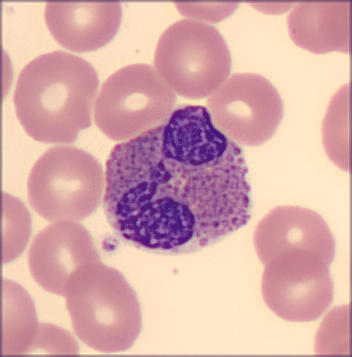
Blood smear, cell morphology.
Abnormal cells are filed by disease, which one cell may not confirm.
Cell type: eosinophil.